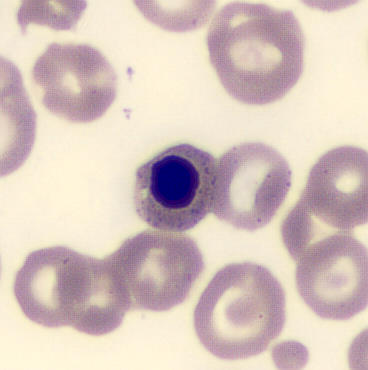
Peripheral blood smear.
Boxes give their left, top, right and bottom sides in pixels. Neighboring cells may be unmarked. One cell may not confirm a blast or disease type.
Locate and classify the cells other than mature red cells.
Erythroblast: left=132, top=140, right=218, bottom=232